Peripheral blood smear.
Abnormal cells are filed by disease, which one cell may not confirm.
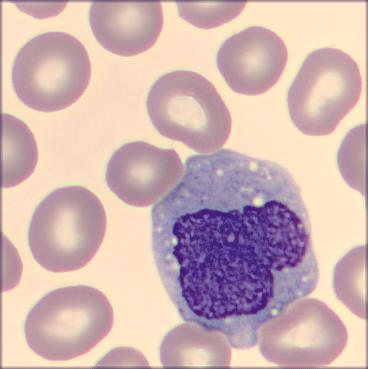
Classified as a monocyte.